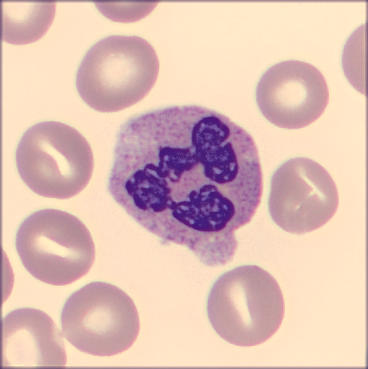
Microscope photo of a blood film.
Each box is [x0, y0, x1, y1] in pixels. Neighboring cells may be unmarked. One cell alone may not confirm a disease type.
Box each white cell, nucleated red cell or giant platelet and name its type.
Neutrophil: [107, 104, 263, 267]